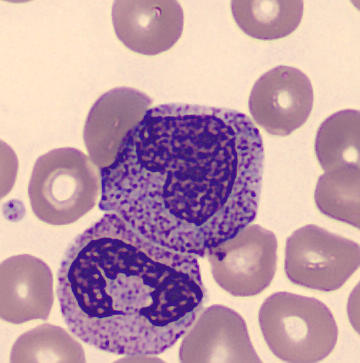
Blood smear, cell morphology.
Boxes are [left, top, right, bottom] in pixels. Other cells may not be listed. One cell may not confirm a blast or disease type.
Metamyelocyte: [102, 100, 262, 266]